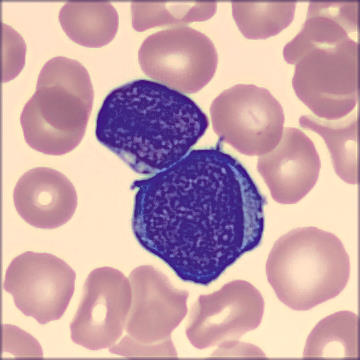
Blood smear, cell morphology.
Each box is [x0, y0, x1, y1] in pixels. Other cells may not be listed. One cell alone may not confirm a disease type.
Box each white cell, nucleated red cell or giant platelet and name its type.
Lymphoblast: [94, 76, 209, 176]
Lymphoblast: [130, 147, 267, 287]